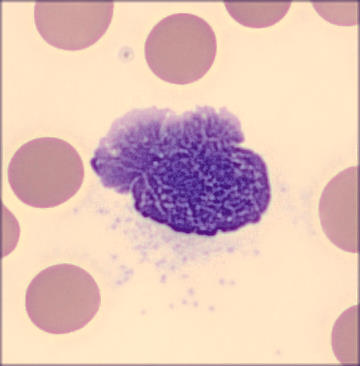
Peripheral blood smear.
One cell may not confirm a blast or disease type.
Lysed cell.